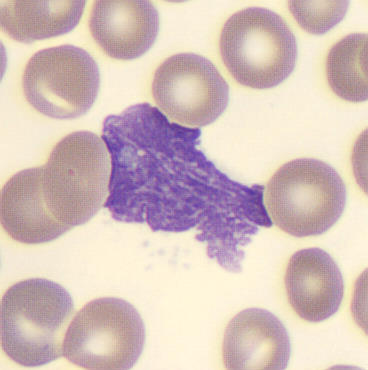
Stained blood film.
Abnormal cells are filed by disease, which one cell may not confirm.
The cell is a lysed cell.